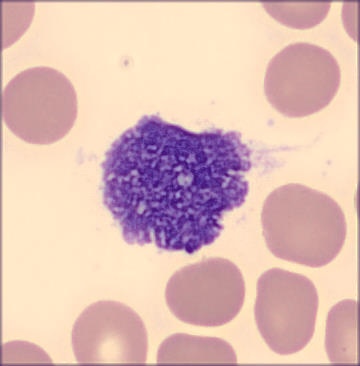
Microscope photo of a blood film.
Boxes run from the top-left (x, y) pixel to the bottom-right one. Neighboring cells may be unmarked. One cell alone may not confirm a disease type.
Lysed cell: (97, 112) to (252, 257)